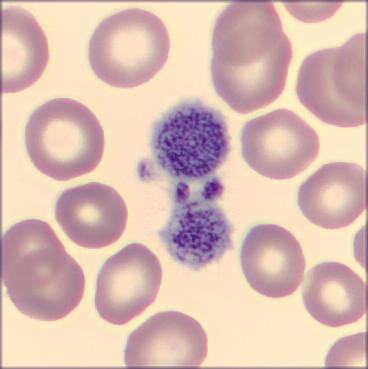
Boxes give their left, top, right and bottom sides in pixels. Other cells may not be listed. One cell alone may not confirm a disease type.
Blood smear, cell morphology.
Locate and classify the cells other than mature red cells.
Giant platelet: left=147, top=102, right=229, bottom=183
Giant platelet: left=168, top=195, right=243, bottom=263